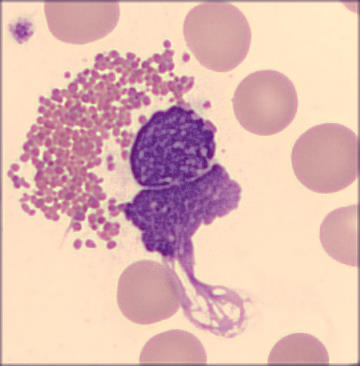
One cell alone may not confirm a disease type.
Stained blood film.
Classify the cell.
The cell is a lysed cell.